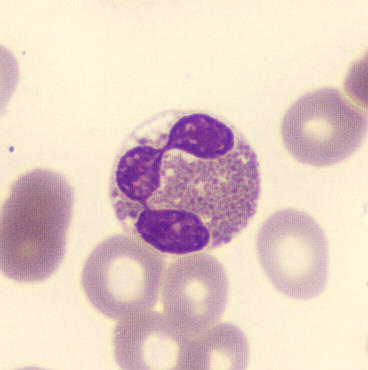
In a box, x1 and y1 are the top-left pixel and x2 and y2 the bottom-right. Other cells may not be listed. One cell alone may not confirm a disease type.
Stained blood film.
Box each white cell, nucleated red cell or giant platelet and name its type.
Eosinophil: x1=107 y1=105 x2=263 y2=256